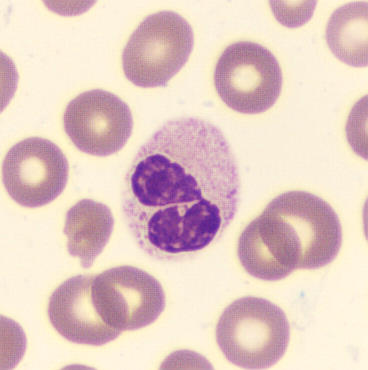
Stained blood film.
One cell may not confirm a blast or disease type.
Cell type: neutrophil.